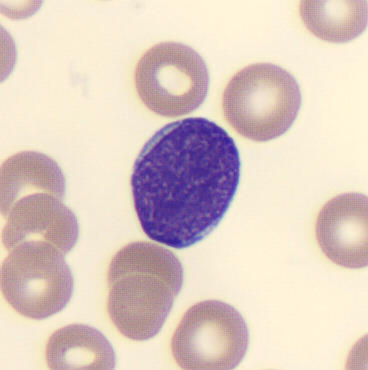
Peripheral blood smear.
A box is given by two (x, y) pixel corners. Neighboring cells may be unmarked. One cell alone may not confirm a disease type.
Lymphoblast: (128, 114)-(243, 251)